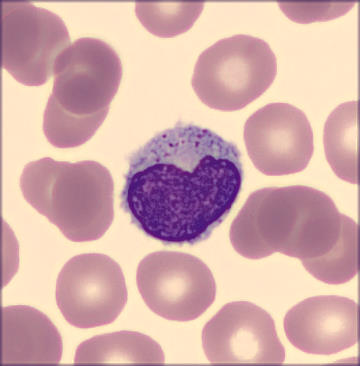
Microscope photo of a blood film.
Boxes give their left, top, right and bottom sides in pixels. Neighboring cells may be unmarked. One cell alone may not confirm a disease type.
Large granular lymphocyte: left=119, top=121, right=244, bottom=246